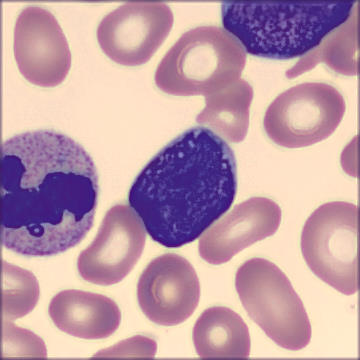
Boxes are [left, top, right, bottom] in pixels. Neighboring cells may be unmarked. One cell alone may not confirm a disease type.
Peripheral blood smear.
3 cells are marked: undifferentiated blast (2) and neutrophil (1).
Neutrophil: [6, 140, 96, 258]
Undifferentiated blast: [127, 124, 239, 248]
Undifferentiated blast: [217, 1, 352, 68]